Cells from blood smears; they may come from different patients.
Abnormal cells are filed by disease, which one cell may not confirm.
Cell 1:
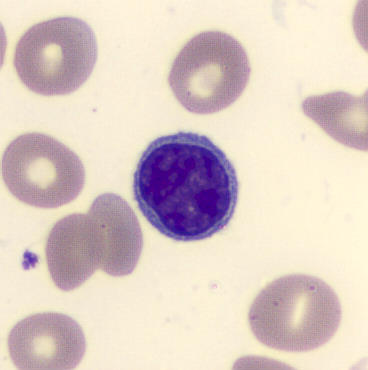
Lymphocyte.
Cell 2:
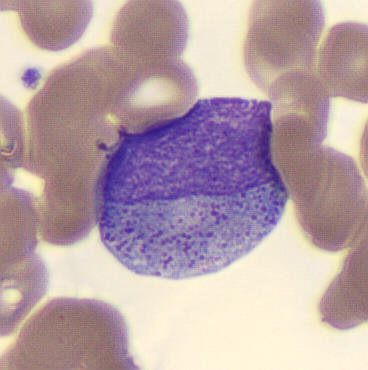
Promyelocyte.
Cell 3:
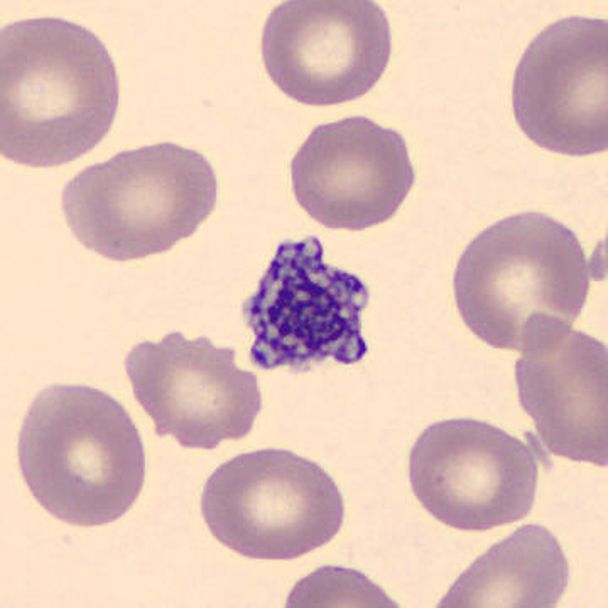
Giant platelet.
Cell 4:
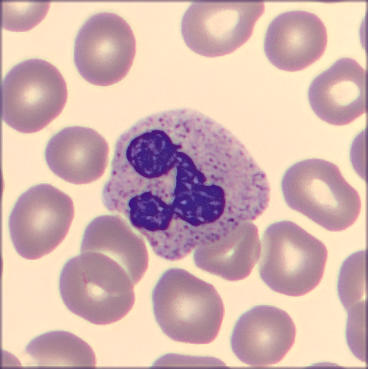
Neutrophil.
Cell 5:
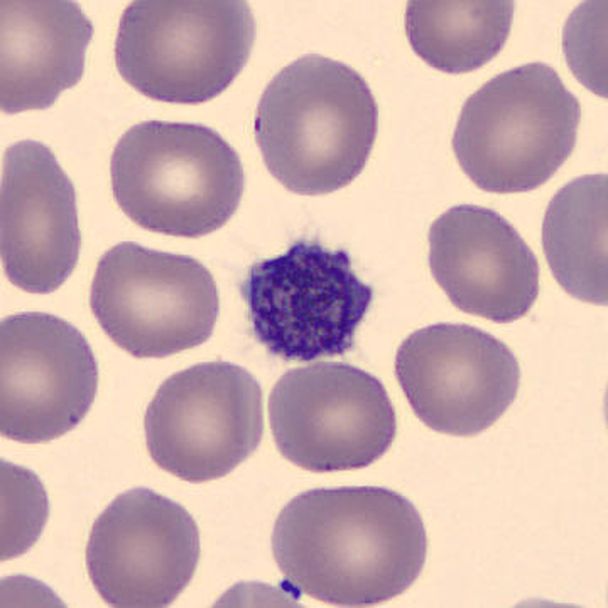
Giant platelet.
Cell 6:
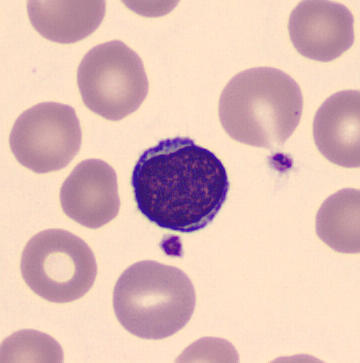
Chronic lymphocytic leukemia cell.